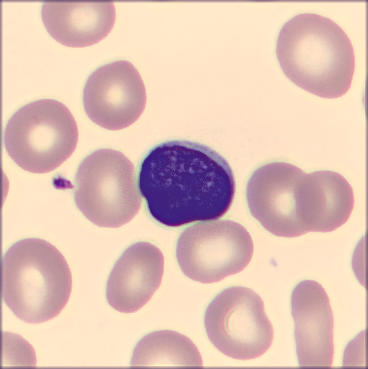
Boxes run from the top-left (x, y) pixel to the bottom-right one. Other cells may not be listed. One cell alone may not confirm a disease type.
Stained blood film.
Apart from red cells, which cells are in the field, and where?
Chronic lymphocytic leukemia cell: (135, 135) to (235, 227)